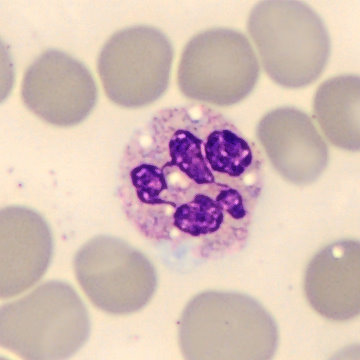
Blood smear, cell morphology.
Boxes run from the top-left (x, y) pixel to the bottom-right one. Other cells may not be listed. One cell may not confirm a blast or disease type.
(114, 101) to (268, 275): neutrophil